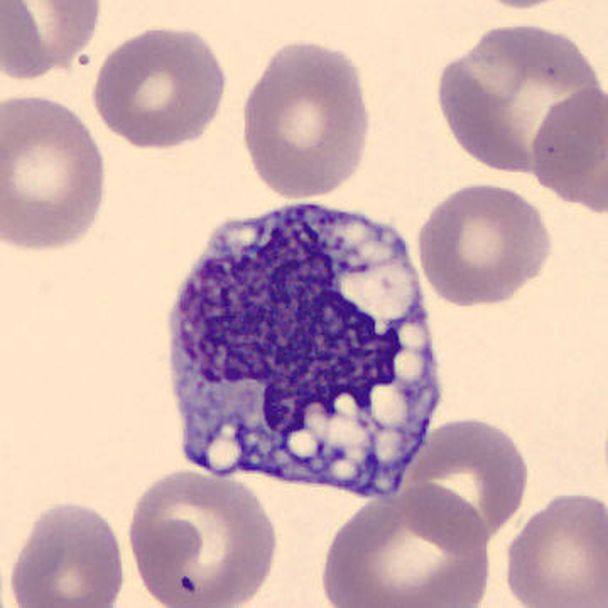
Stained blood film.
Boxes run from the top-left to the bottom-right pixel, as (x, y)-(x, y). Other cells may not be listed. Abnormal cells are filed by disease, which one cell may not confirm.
(161, 199)-(442, 498): monocyte